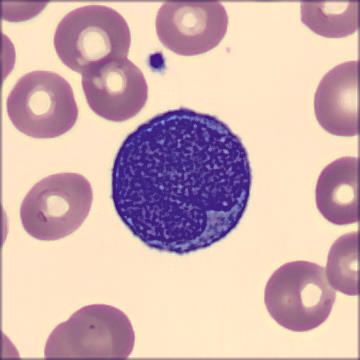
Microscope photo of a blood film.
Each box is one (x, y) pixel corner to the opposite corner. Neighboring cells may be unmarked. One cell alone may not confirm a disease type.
(109, 106) to (254, 256): acute promyelocytic leukemia (AML-M3) cell